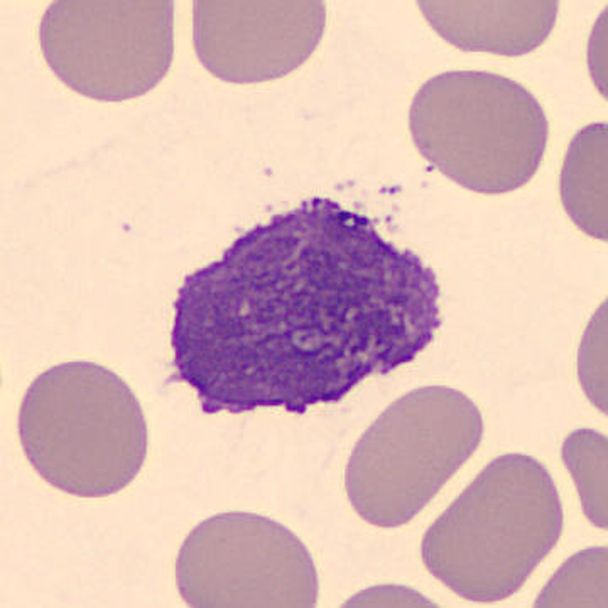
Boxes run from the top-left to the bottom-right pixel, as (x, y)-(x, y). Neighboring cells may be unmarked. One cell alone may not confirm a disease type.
Peripheral blood smear.
Lysed cell: (168, 195)-(442, 418)